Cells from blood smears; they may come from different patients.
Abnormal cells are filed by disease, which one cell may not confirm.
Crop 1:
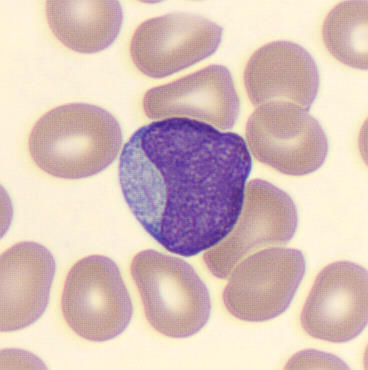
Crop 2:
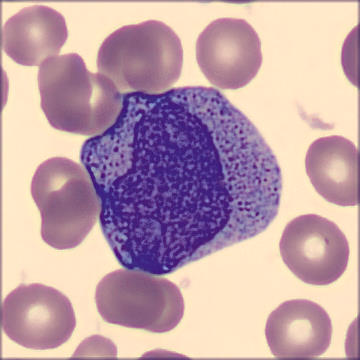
Crop 1: myeloblast
Crop 2: acute promyelocytic leukemia (AML-M3) cell